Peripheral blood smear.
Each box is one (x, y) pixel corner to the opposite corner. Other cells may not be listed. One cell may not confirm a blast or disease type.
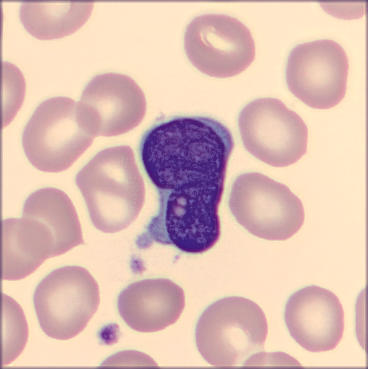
Sézary cell: (137, 112) to (233, 251)